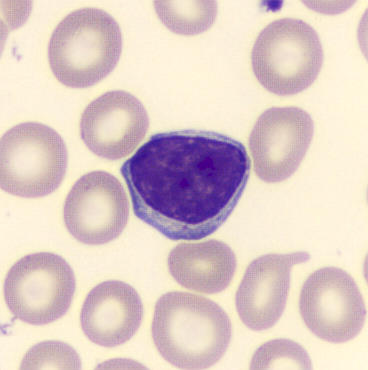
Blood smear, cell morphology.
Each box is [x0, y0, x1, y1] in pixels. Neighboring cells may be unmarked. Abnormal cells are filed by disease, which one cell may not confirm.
Lymphocyte: [121, 124, 252, 241]